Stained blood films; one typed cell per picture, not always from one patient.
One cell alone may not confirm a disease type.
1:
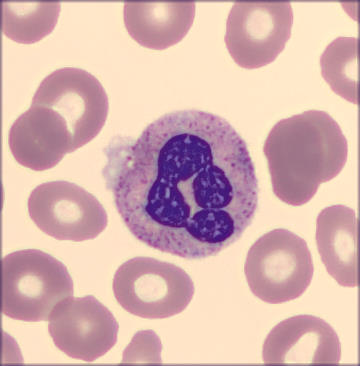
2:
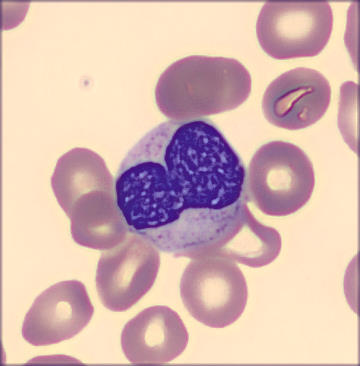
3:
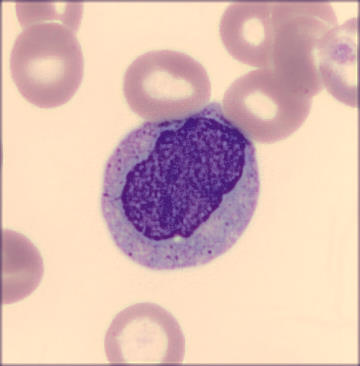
1: neutrophil
2: metamyelocyte
3: monocyte